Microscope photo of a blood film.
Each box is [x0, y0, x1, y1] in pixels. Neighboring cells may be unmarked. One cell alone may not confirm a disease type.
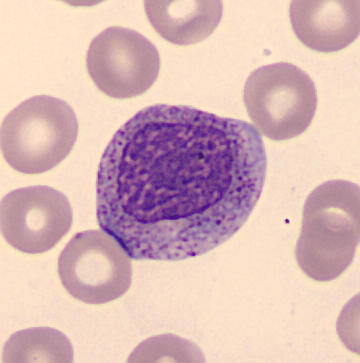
Myelocyte: [91, 102, 268, 263]